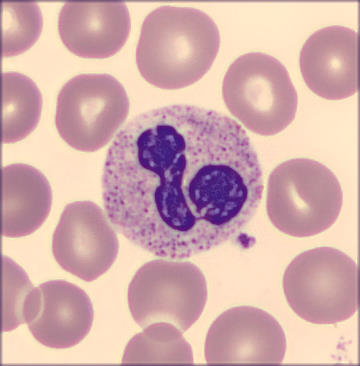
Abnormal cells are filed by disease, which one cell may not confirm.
Blood smear, cell morphology.
Classified as a neutrophil.